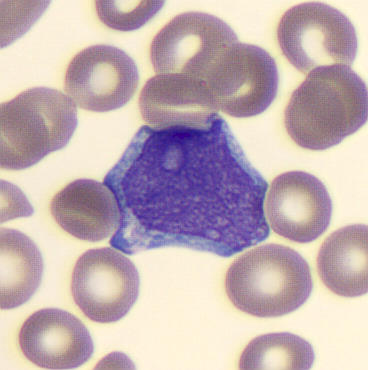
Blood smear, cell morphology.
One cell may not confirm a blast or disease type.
Myeloblast.